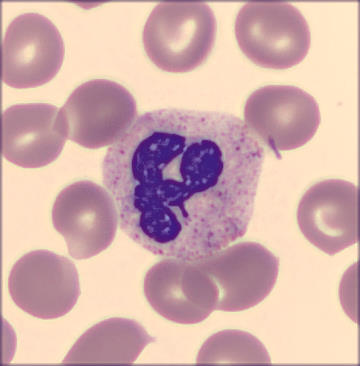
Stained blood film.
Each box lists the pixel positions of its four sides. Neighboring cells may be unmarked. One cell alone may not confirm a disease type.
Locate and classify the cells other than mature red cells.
Neutrophil: left=100, top=106, right=263, bottom=264